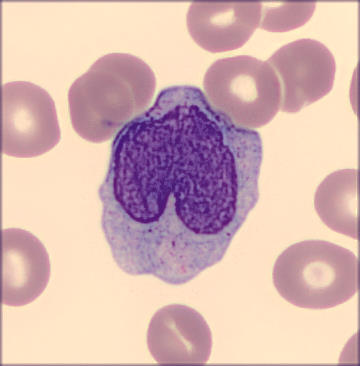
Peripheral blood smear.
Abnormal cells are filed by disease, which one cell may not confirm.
This is a monocyte.